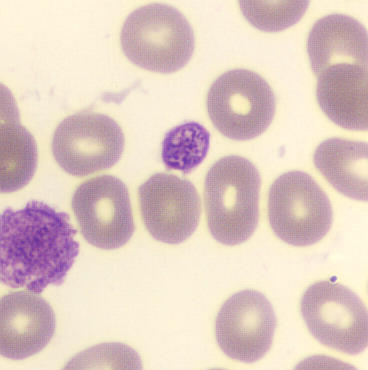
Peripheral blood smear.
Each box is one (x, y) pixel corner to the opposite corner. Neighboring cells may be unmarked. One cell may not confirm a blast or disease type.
Giant platelet: (138, 100) to (219, 198)